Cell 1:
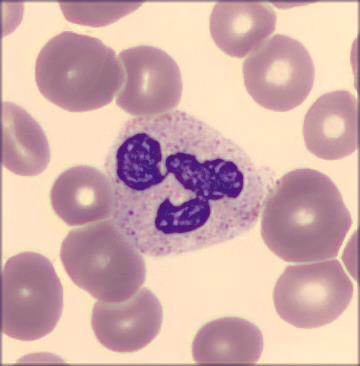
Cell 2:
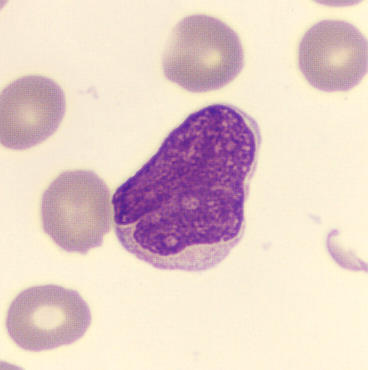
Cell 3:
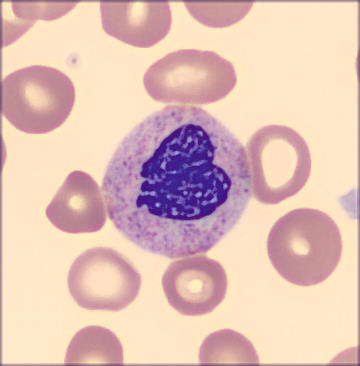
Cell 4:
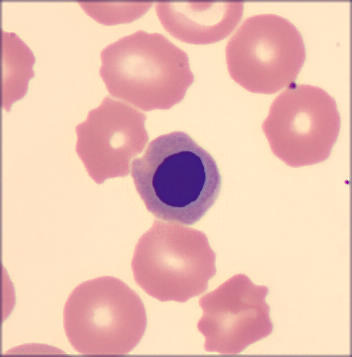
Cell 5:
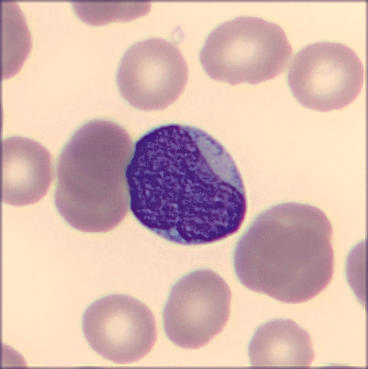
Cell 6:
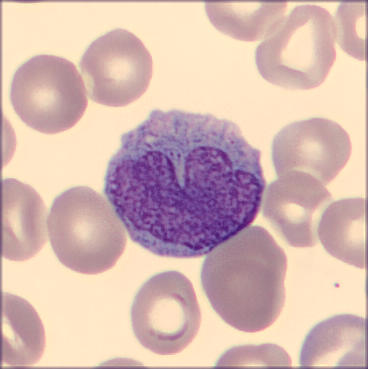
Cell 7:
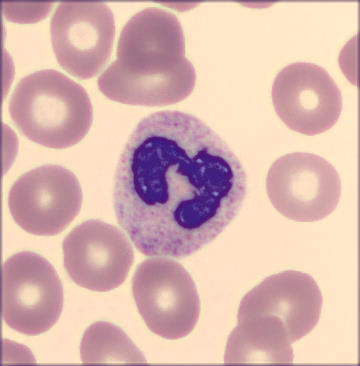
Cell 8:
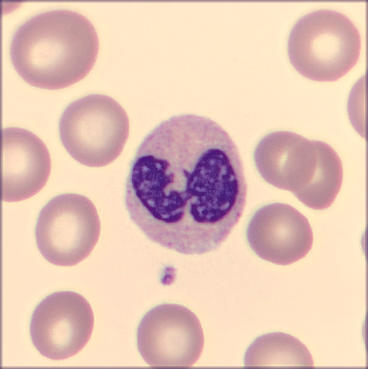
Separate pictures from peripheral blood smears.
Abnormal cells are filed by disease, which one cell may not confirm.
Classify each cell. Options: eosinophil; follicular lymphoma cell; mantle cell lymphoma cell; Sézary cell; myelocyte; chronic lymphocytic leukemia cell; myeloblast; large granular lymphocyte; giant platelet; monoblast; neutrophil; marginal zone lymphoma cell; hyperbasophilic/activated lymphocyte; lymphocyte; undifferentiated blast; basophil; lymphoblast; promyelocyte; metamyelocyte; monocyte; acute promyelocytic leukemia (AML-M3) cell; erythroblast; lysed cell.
Cell 1: neutrophil
Cell 2: acute promyelocytic leukemia (AML-M3) cell
Cell 3: neutrophil
Cell 4: erythroblast
Cell 5: undifferentiated blast
Cell 6: monocyte
Cell 7: neutrophil
Cell 8: neutrophil